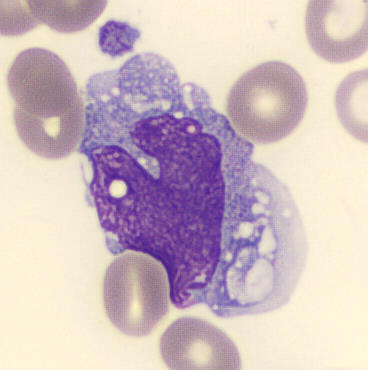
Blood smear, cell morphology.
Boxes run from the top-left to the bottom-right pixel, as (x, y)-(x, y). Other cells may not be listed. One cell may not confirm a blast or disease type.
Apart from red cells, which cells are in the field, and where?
Monocyte: (77, 55)-(306, 322)